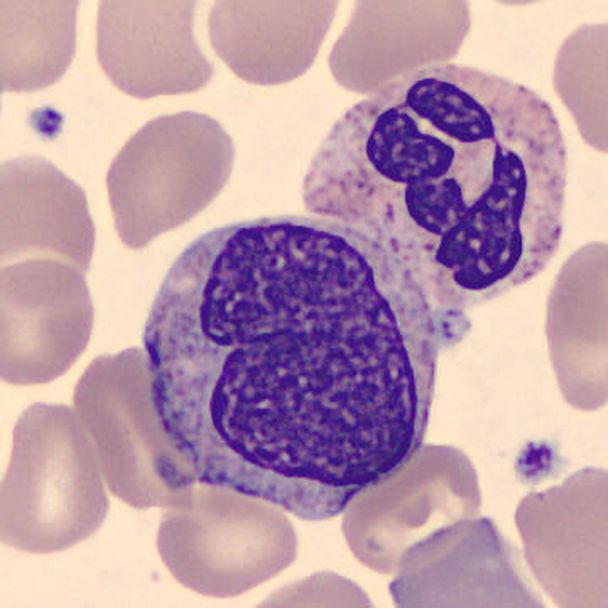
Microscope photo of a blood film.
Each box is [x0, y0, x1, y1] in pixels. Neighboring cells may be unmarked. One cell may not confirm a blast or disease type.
[141, 214, 438, 520]: metamyelocyte